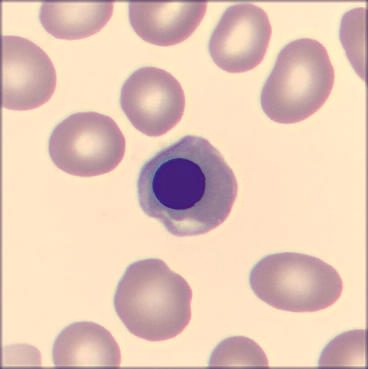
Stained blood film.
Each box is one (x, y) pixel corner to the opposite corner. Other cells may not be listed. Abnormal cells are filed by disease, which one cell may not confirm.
Erythroblast: (135, 134) to (237, 238)